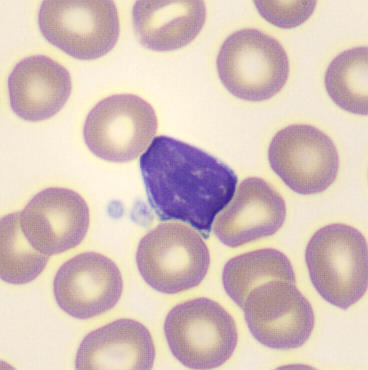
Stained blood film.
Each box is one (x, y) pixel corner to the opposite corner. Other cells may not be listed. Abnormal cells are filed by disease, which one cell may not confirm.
Chronic lymphocytic leukemia cell: (137, 131) to (241, 233)